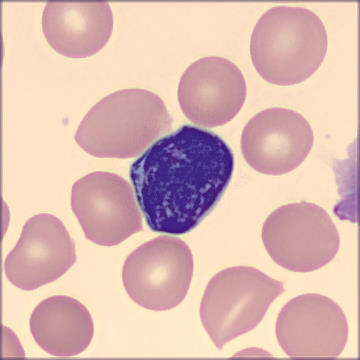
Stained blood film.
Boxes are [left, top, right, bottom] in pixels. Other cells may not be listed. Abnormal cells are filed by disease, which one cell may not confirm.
Chronic lymphocytic leukemia cell: [129, 122, 235, 234]